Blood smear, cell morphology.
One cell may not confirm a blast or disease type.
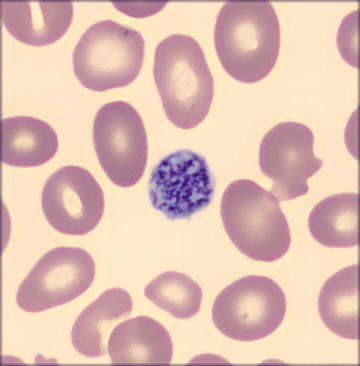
The cell is a giant platelet.